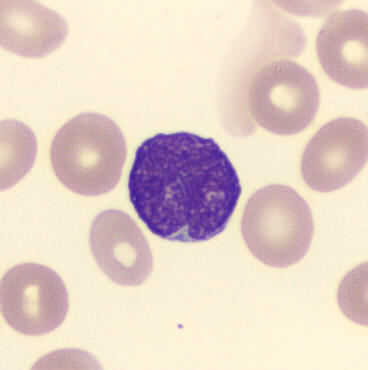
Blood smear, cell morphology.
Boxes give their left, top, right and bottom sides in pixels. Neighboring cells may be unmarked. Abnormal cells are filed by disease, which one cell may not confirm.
left=127, top=127, right=242, bottom=245: mantle cell lymphoma cell